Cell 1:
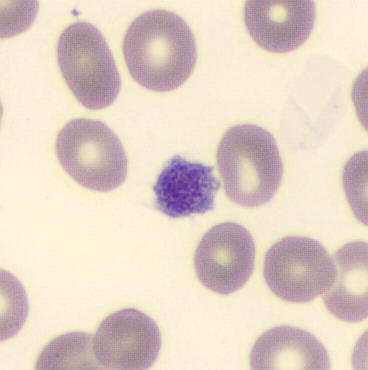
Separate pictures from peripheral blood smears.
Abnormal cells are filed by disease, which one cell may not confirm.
Giant platelet.
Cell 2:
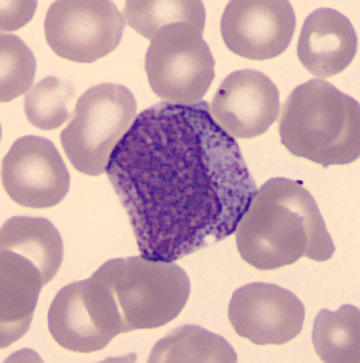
Large granular lymphocyte.
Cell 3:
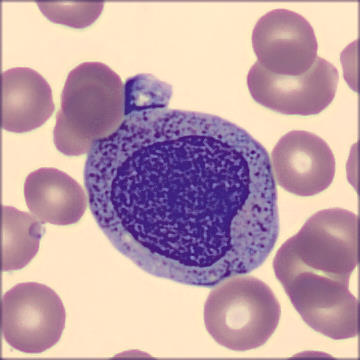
Acute promyelocytic leukemia (AML-M3) cell.